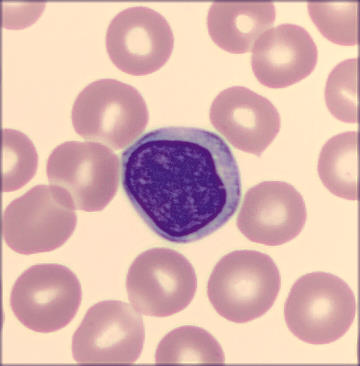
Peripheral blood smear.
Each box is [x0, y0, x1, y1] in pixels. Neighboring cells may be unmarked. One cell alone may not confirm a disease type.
Lymphocyte: [120, 123, 241, 244]